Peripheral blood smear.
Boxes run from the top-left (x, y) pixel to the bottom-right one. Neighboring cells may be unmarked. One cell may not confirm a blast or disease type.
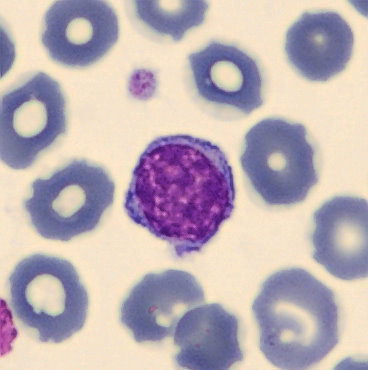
(0, 281) to (19, 368): chronic lymphocytic leukemia cell
(122, 131) to (238, 258): chronic lymphocytic leukemia cell